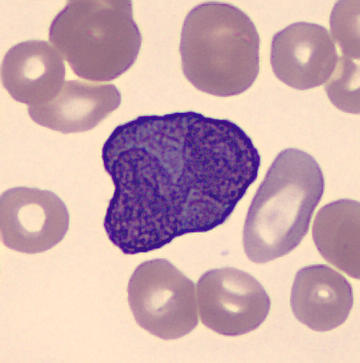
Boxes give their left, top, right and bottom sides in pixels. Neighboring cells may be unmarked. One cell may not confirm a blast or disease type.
Microscope photo of a blood film.
left=100, top=105, right=261, bottom=252: acute promyelocytic leukemia (AML-M3) cell